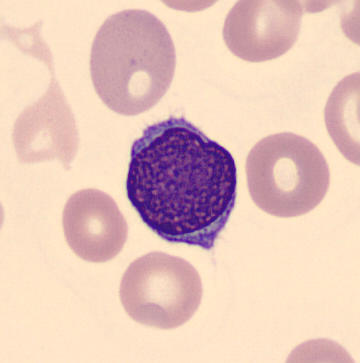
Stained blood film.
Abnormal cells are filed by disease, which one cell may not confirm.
Marginal zone lymphoma cell.